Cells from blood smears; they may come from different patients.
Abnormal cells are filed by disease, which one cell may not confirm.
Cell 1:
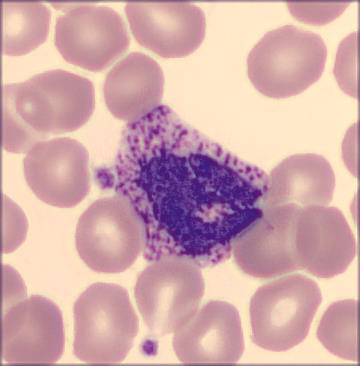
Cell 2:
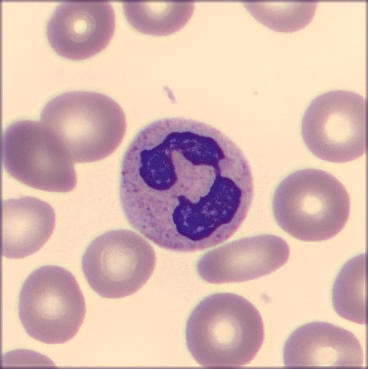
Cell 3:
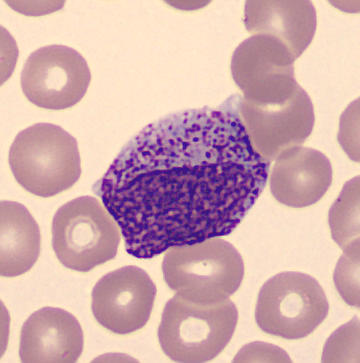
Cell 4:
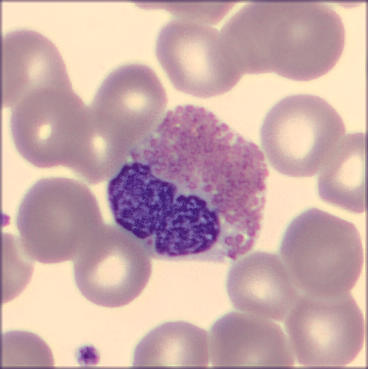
Cell 1: basophil
Cell 2: neutrophil
Cell 3: myelocyte
Cell 4: eosinophil